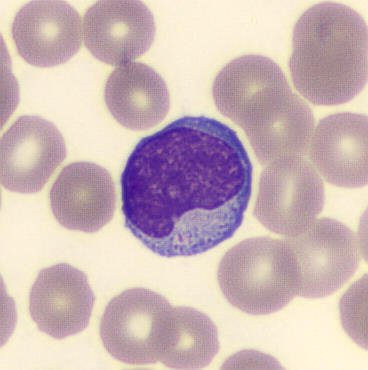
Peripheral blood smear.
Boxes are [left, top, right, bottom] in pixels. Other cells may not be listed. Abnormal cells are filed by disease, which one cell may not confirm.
Hyperbasophilic/activated lymphocyte: [116, 113, 257, 262]